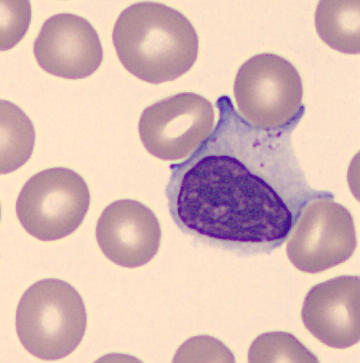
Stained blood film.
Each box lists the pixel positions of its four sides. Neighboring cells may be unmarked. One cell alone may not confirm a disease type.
Large granular lymphocyte: left=165, top=100, right=308, bottom=257